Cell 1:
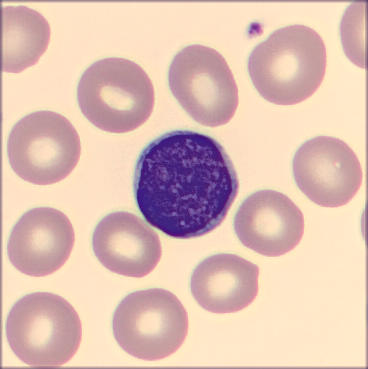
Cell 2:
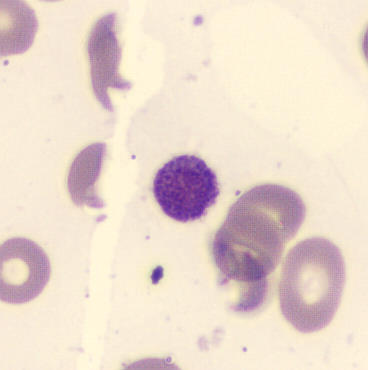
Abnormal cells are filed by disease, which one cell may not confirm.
Stained blood films; one typed cell per picture, not always from one patient.
Cell 1: chronic lymphocytic leukemia cell
Cell 2: giant platelet